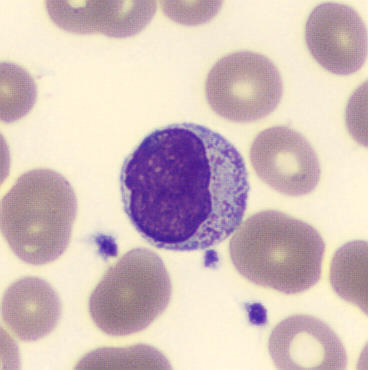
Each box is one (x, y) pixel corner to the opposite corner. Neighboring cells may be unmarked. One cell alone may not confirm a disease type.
Stained blood film.
(117, 120) to (251, 253): large granular lymphocyte